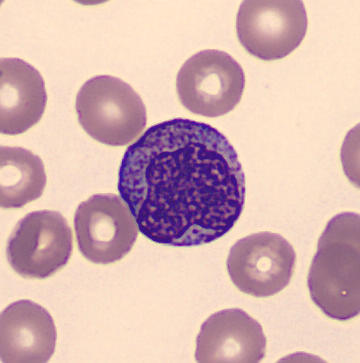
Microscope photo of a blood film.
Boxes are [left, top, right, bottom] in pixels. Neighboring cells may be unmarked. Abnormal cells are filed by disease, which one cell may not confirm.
[116, 116, 248, 250]: metamyelocyte